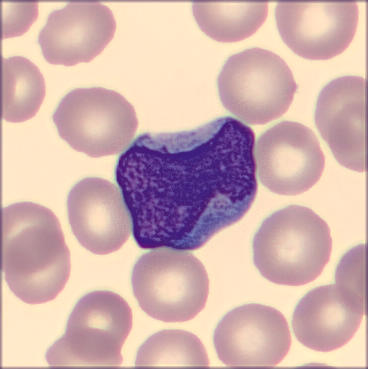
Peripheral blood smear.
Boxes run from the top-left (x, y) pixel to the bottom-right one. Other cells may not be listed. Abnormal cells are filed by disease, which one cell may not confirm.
(114, 115) to (260, 253): lymphoblast